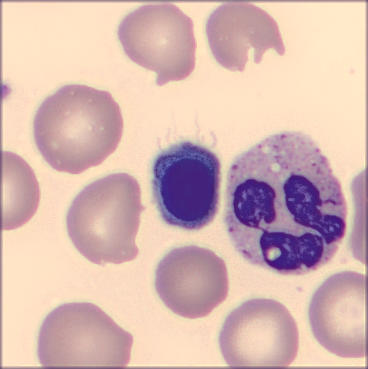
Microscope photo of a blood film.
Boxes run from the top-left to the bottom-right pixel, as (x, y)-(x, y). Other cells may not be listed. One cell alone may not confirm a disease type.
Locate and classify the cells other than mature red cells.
Erythroblast: (149, 140)-(224, 230)
Neutrophil: (222, 129)-(349, 277)